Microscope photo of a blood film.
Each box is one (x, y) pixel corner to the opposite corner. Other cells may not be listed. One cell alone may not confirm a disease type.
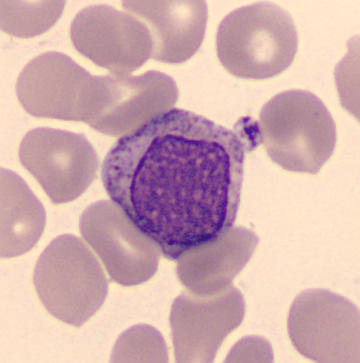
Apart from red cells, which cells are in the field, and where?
Myelocyte: (100, 106) to (246, 262)